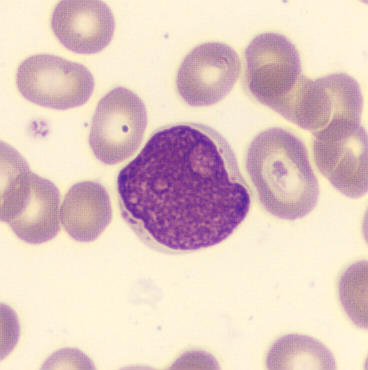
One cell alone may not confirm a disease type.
Blood smear, cell morphology.
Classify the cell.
Lymphoblast.